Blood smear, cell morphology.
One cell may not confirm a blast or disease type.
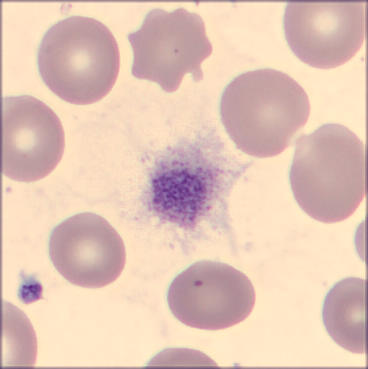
The cell is a giant platelet.